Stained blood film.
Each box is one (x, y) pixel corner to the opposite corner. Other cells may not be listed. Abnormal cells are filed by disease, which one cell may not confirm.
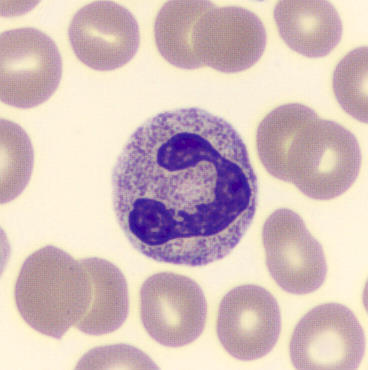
Neutrophil: (110, 105) to (260, 269)